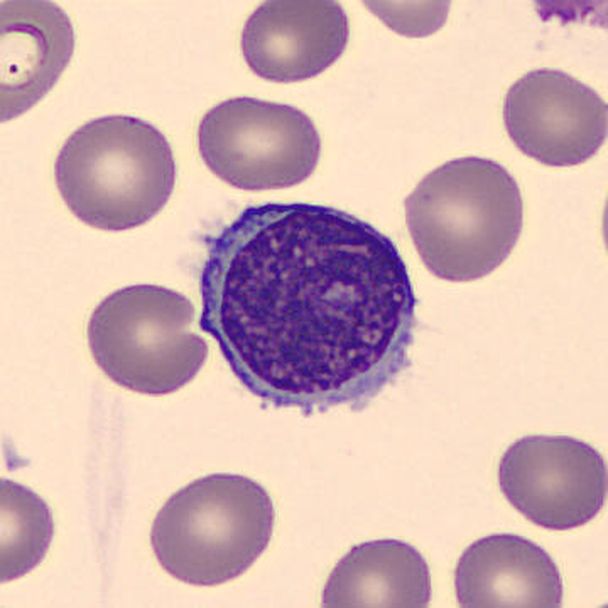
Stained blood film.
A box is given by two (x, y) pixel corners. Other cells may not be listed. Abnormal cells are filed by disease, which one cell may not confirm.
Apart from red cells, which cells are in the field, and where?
Marginal zone lymphoma cell: (201, 197)-(422, 419)
Marginal zone lymphoma cell: (524, 0)-(608, 33)